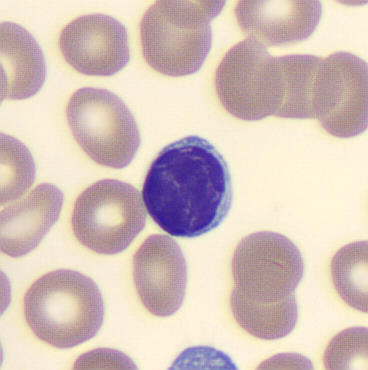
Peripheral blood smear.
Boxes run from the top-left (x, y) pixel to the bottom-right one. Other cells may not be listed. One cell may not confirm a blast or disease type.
Chronic lymphocytic leukemia cell: (141, 131) to (236, 240)
Chronic lymphocytic leukemia cell: (149, 342) to (252, 370)